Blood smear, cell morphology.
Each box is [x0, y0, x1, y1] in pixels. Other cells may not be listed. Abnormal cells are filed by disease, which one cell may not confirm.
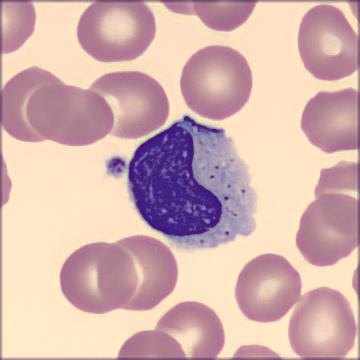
Large granular lymphocyte: [125, 114, 257, 253]